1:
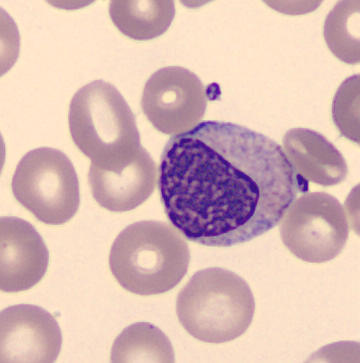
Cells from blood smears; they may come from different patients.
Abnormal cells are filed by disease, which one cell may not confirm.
Myelocyte.
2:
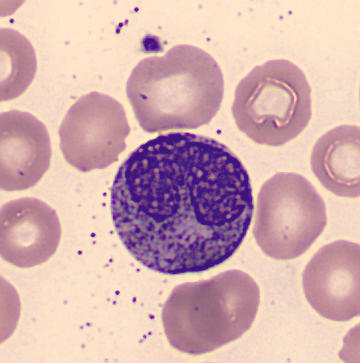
Metamyelocyte.
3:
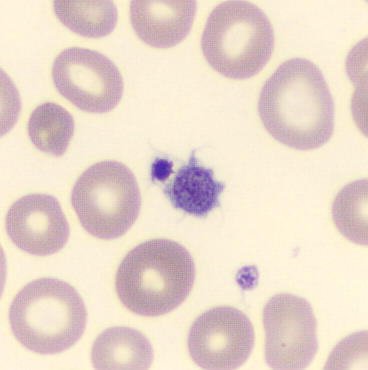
Giant platelet.
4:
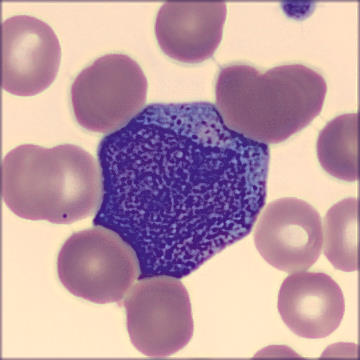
Promyelocyte.
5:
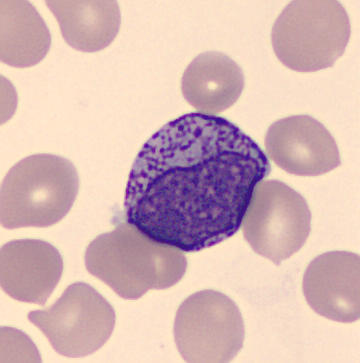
Myelocyte.
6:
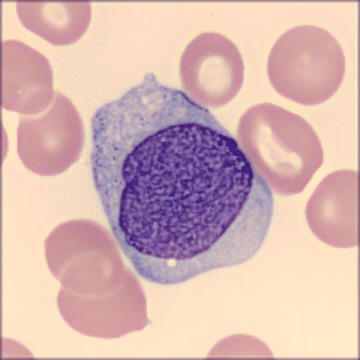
Monoblast.